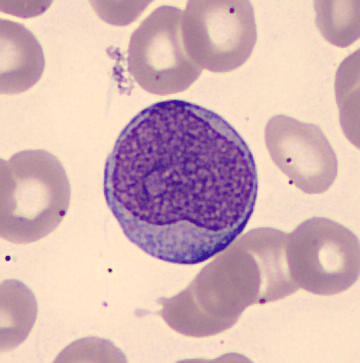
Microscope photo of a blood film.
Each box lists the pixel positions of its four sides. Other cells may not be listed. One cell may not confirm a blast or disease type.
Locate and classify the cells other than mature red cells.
Mantle cell lymphoma cell: left=99, top=98, right=260, bottom=267